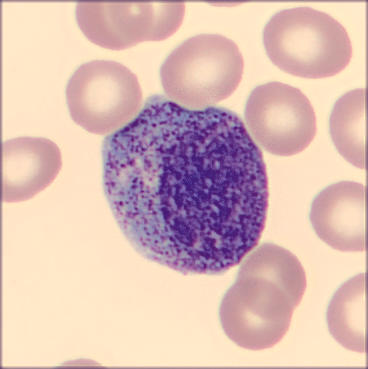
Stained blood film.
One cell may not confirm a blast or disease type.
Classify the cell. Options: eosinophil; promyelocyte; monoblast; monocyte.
The cell is a promyelocyte.